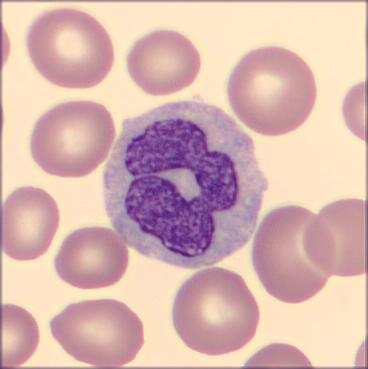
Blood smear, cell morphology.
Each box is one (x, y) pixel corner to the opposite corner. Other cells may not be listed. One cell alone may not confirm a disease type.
Monocyte: (100, 99) to (267, 271)